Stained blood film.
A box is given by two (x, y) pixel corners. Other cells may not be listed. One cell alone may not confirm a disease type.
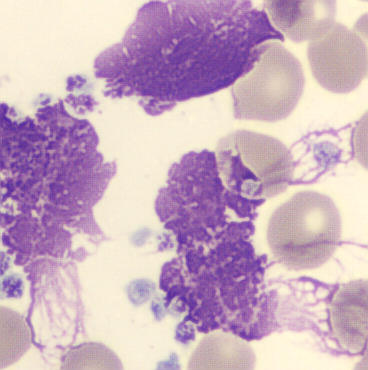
3 cells are marked: lysed cell (3).
(0, 89)-(113, 310): lysed cell
(93, 0)-(279, 117): lysed cell
(153, 146)-(273, 344): lysed cell